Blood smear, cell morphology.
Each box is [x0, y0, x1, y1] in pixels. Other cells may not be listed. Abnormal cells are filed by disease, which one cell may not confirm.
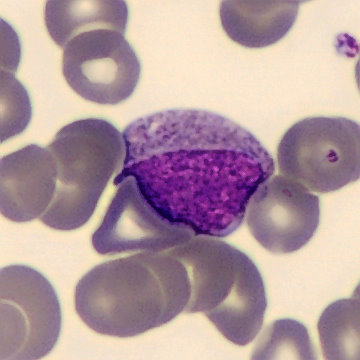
Myelocyte: [115, 102, 273, 238]